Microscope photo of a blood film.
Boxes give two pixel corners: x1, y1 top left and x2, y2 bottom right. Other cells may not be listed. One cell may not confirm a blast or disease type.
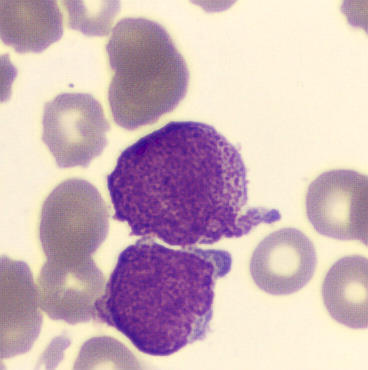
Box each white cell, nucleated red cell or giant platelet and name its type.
Acute promyelocytic leukemia (AML-M3) cell: x1=98 y1=237 x2=227 y2=357
Acute promyelocytic leukemia (AML-M3) cell: x1=106 y1=118 x2=252 y2=249